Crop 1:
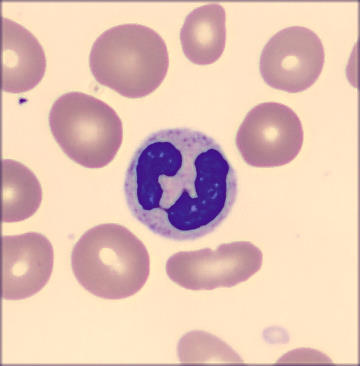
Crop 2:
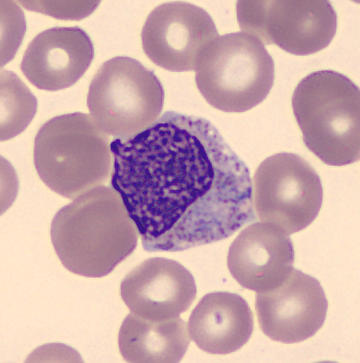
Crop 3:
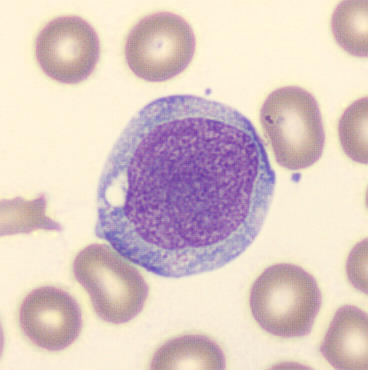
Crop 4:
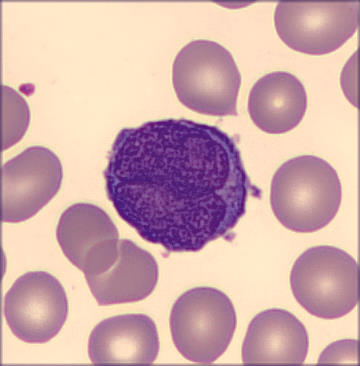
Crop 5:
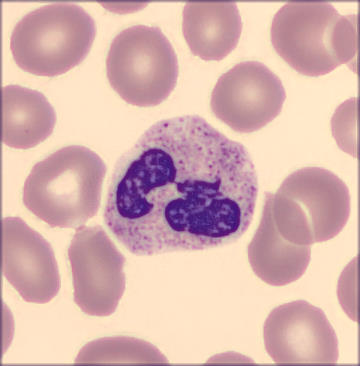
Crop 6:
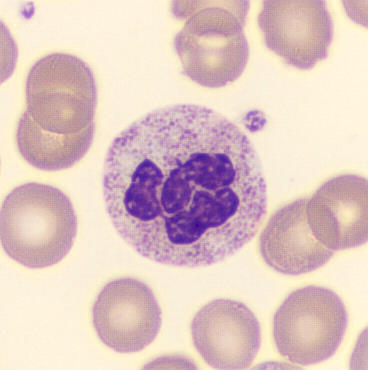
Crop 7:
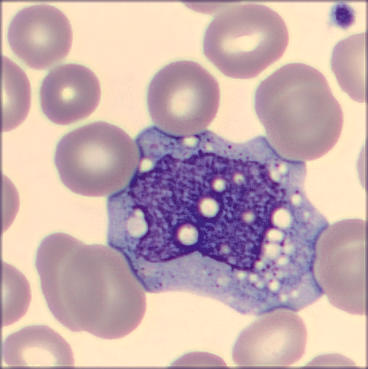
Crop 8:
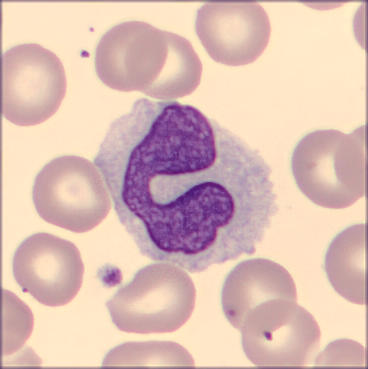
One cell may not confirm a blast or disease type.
Stained blood films; one typed cell per picture, not always from one patient.
Crop 1: neutrophil
Crop 2: myelocyte
Crop 3: monoblast
Crop 4: acute promyelocytic leukemia (AML-M3) cell
Crop 5: neutrophil
Crop 6: neutrophil
Crop 7: monocyte
Crop 8: monocyte